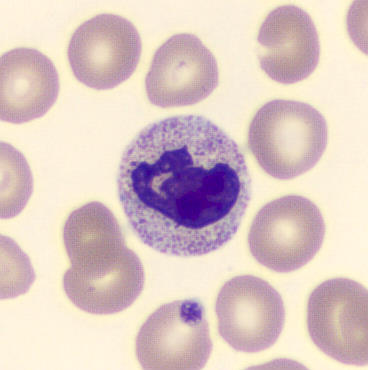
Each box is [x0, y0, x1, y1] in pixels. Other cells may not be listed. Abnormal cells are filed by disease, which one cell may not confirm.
Microscope photo of a blood film.
[114, 113, 254, 260]: neutrophil